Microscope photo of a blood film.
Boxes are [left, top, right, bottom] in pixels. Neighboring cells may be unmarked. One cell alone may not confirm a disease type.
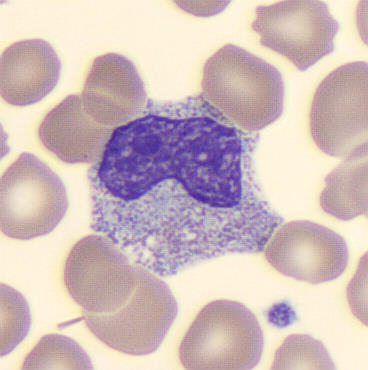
Metamyelocyte: [85, 90, 279, 280]